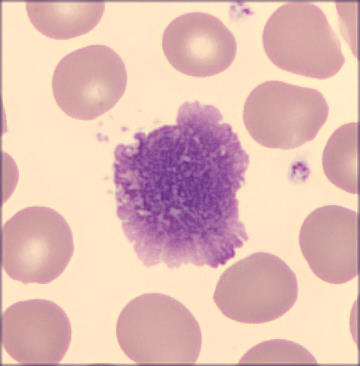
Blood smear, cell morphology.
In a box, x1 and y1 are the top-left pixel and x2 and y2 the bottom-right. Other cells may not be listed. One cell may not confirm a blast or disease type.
x1=110 y1=103 x2=250 y2=270: lysed cell